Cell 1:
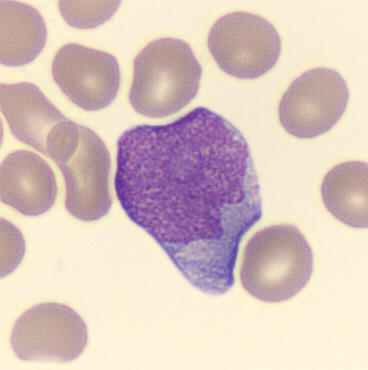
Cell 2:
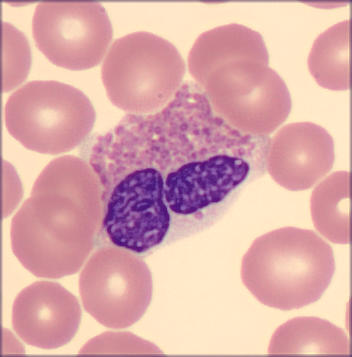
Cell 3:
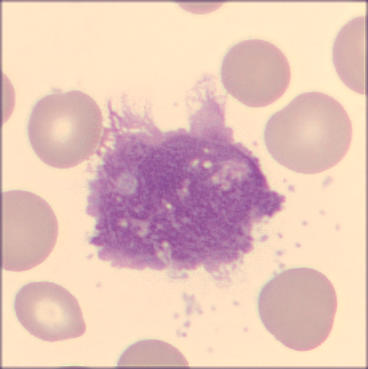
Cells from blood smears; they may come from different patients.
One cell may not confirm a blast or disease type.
Cell 1: undifferentiated blast
Cell 2: eosinophil
Cell 3: lysed cell